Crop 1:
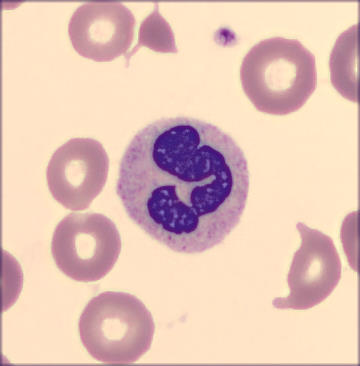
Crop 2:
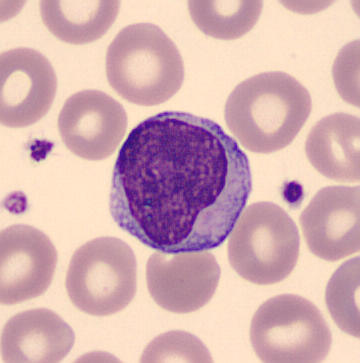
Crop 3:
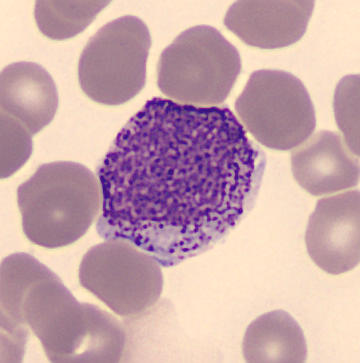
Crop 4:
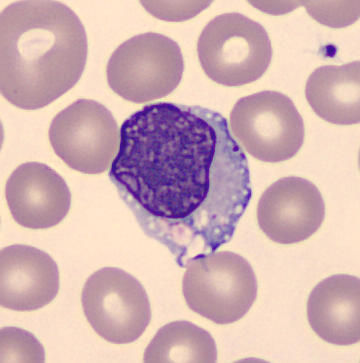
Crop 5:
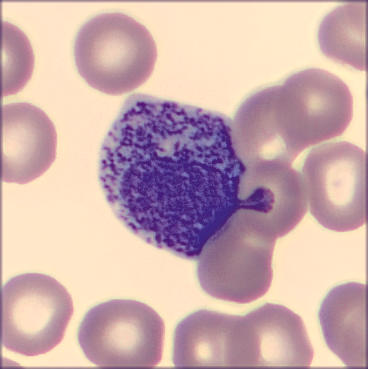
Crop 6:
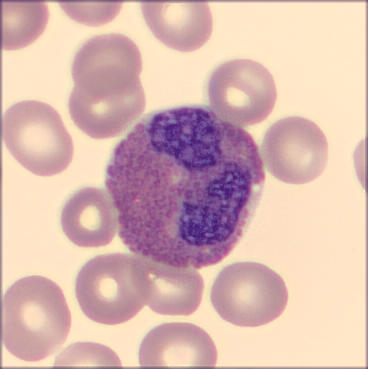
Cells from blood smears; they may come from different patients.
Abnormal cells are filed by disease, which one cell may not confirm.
Crop 1: neutrophil
Crop 2: lymphocyte
Crop 3: promyelocyte
Crop 4: hyperbasophilic/activated lymphocyte
Crop 5: promyelocyte
Crop 6: eosinophil